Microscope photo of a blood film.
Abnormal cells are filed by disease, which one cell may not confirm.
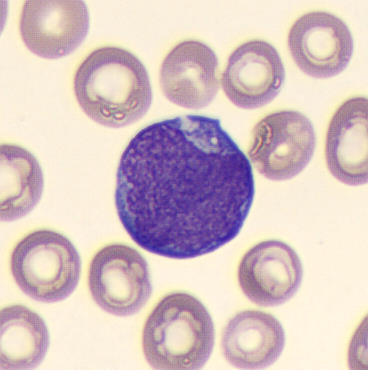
This is an acute promyelocytic leukemia (AML-M3) cell.